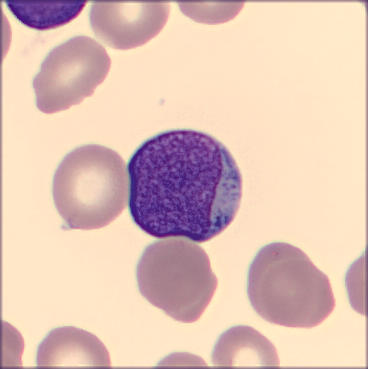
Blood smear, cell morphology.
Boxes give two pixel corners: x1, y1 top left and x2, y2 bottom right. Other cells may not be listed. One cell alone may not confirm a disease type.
Undifferentiated blast: x1=125 y1=127 x2=242 y2=243